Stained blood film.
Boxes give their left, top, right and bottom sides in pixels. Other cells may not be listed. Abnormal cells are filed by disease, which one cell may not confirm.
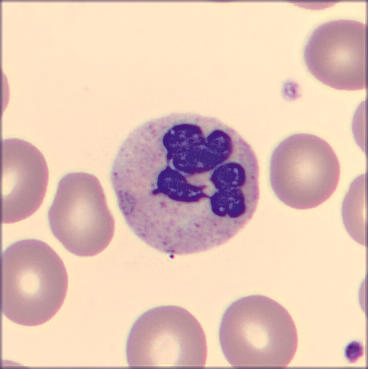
Neutrophil: left=109, top=108, right=261, bottom=257